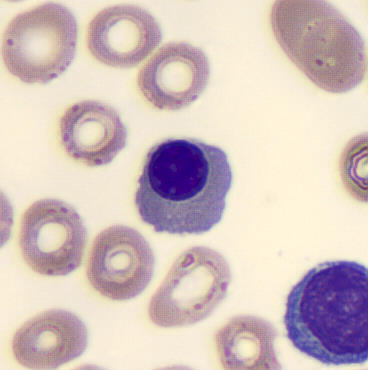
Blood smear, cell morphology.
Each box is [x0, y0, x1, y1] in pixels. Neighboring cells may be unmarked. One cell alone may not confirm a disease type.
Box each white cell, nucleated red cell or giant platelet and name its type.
Erythroblast: [133, 129, 237, 238]
Lymphocyte: [280, 254, 368, 369]